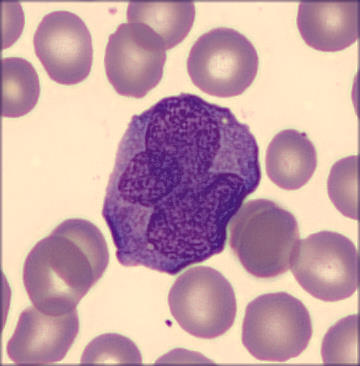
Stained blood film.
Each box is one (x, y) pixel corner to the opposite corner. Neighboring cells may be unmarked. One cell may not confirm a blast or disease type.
(100, 91) to (261, 276): acute promyelocytic leukemia (AML-M3) cell